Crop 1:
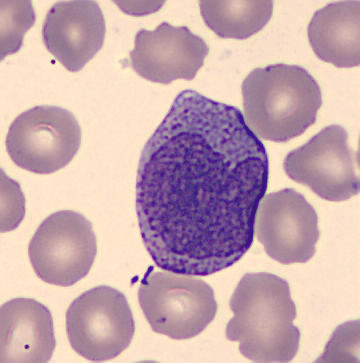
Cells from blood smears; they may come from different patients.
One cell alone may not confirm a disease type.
Acute promyelocytic leukemia (AML-M3) cell.
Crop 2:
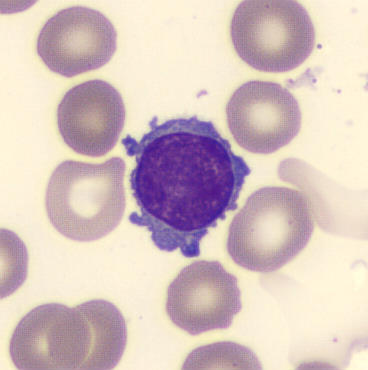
Lymphocyte.
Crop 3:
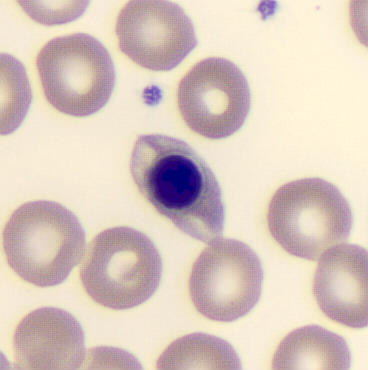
Erythroblast.